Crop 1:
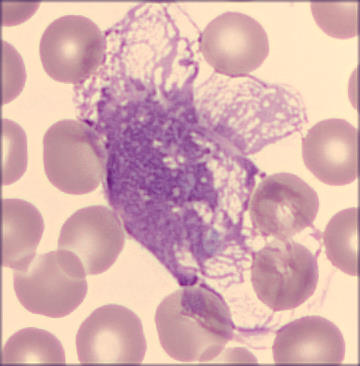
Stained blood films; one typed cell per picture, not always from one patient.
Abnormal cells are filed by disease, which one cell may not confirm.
Lysed cell.
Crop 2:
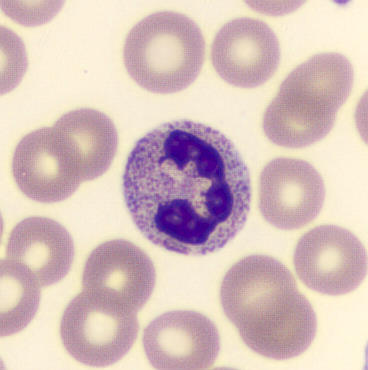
Neutrophil.
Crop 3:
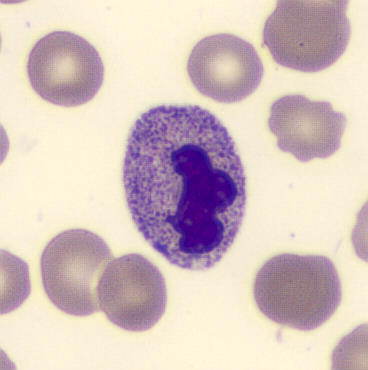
Neutrophil.
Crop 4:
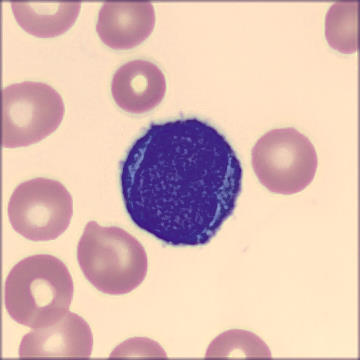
Acute promyelocytic leukemia (AML-M3) cell.
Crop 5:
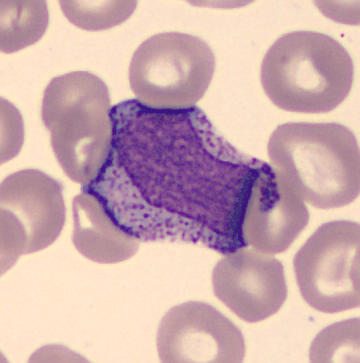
Large granular lymphocyte.
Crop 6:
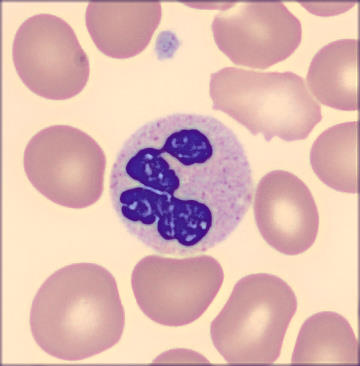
Neutrophil.